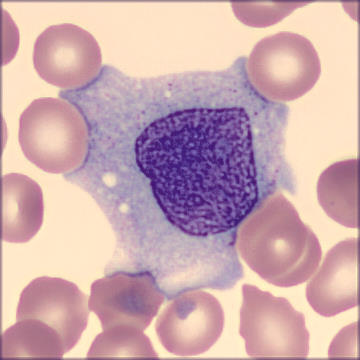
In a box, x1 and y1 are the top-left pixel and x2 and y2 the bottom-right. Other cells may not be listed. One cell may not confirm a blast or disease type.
Stained blood film.
Monoblast: x1=58 y1=61 x2=297 y2=290